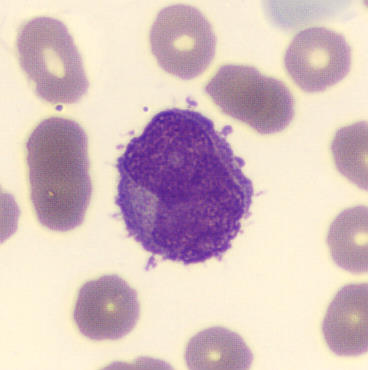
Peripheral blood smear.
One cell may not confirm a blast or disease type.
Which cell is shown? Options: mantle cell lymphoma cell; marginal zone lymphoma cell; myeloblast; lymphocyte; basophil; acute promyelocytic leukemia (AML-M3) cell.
Acute promyelocytic leukemia (AML-M3) cell.